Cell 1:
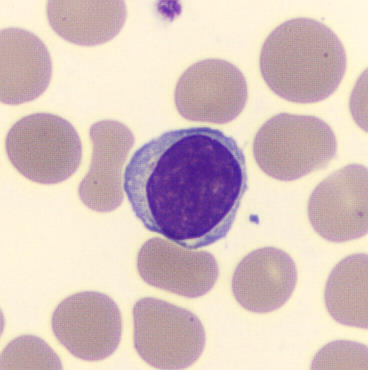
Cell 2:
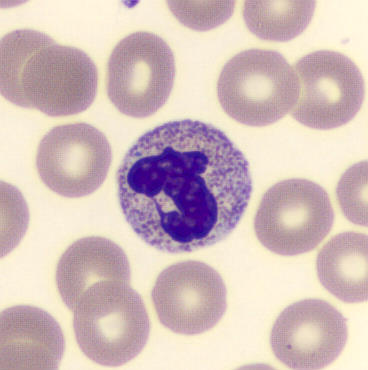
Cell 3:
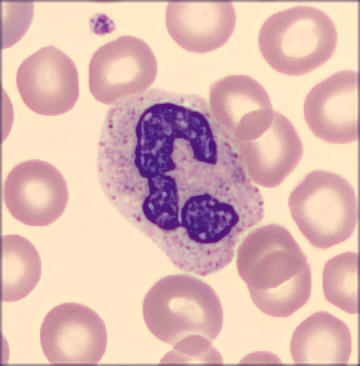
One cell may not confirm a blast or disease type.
Cells from blood smears; they may come from different patients.
Cell 1: lymphocyte
Cell 2: neutrophil
Cell 3: neutrophil